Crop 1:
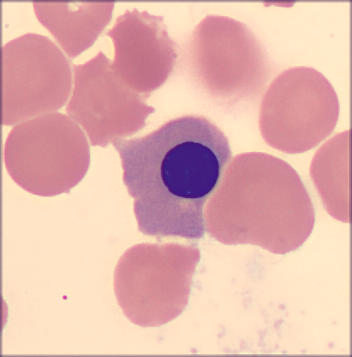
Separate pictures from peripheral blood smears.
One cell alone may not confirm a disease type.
Erythroblast.
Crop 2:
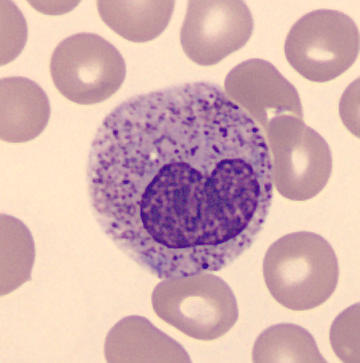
Metamyelocyte.
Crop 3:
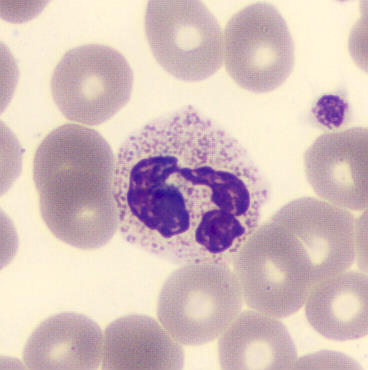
Neutrophil.